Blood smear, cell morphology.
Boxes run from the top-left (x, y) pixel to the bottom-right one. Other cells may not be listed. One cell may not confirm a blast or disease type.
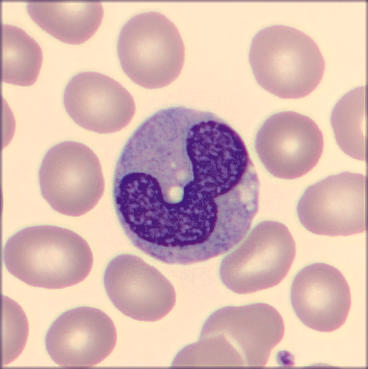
Monocyte: (110, 106) to (260, 266)